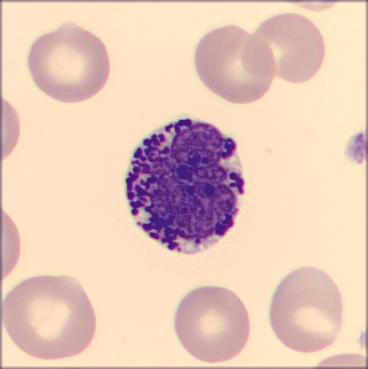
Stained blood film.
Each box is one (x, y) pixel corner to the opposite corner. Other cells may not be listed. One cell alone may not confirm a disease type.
(122, 116) to (246, 256): basophil